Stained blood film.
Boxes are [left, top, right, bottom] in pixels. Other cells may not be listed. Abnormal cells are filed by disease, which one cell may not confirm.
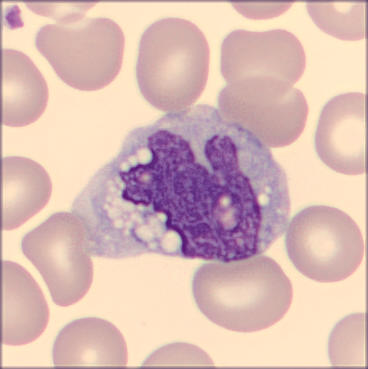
Monocyte: [74, 102, 289, 262]